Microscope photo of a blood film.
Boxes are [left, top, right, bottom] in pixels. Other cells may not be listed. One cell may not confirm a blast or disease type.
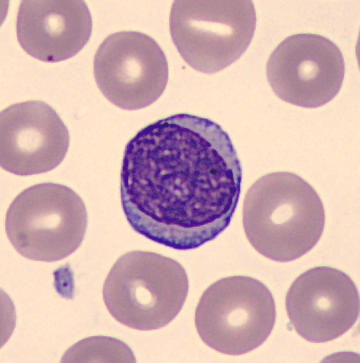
[119, 112, 242, 253]: chronic lymphocytic leukemia cell